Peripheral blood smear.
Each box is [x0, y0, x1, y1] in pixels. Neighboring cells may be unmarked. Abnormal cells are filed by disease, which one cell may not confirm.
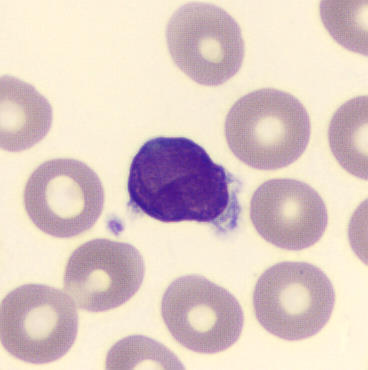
Sézary cell: [125, 132, 242, 229]